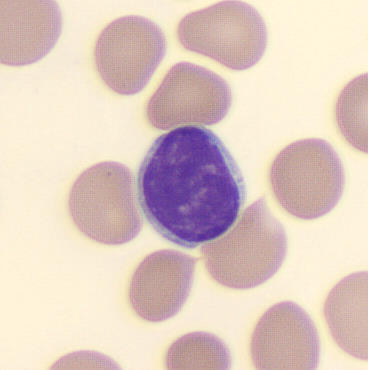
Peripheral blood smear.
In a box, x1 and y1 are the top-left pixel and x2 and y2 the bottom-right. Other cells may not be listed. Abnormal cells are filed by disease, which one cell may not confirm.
x1=132 y1=121 x2=248 y2=251: chronic lymphocytic leukemia cell